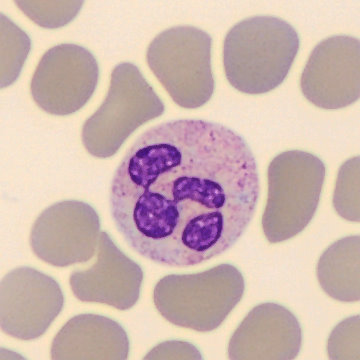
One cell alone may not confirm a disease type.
Blood smear, cell morphology.
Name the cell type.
This is a neutrophil.